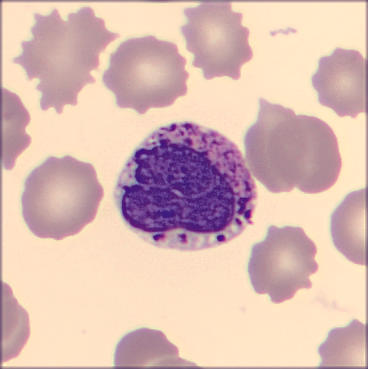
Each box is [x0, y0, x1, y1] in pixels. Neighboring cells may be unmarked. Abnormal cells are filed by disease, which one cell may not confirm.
Microscope photo of a blood film.
Basophil: [113, 119, 258, 254]